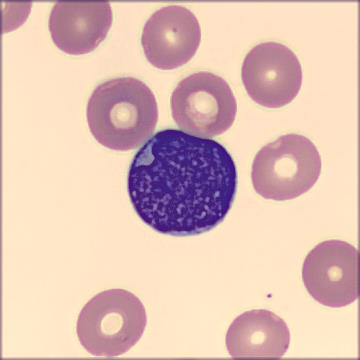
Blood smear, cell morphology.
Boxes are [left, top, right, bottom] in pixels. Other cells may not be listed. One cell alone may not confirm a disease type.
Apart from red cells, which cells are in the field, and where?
Lymphoblast: [126, 127, 238, 238]